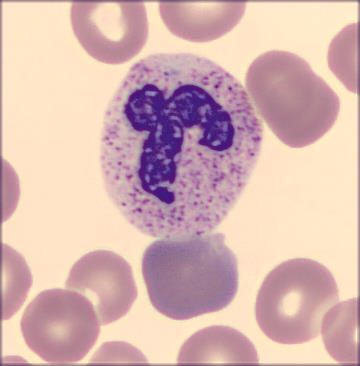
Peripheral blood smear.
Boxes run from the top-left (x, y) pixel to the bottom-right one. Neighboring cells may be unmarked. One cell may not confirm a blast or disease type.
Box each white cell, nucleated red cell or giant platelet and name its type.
Neutrophil: (98, 50) to (263, 239)